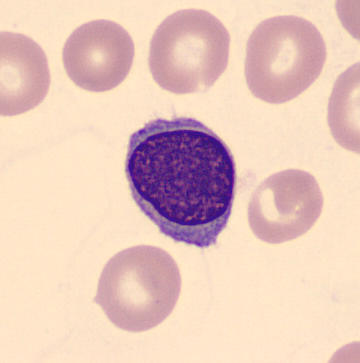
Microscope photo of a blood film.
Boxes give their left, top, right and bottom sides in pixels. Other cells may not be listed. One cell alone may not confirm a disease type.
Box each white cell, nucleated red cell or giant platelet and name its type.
Marginal zone lymphoma cell: left=124, top=114, right=237, bottom=246